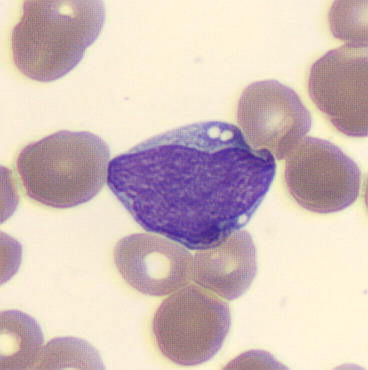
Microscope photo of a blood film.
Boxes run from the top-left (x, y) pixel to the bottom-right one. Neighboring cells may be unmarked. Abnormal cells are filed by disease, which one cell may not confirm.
(107, 116) to (276, 253): myeloblast